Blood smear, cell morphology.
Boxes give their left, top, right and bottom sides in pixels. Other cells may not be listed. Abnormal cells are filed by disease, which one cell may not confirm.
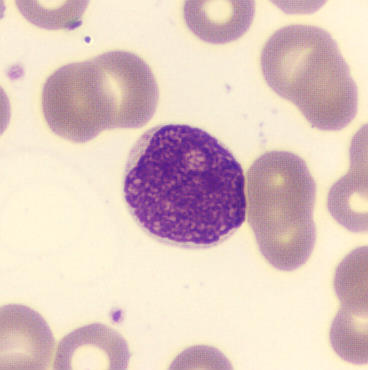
left=121, top=122, right=248, bottom=251: myeloblast